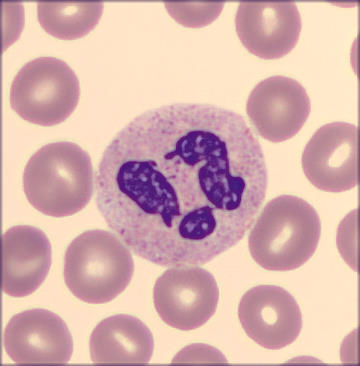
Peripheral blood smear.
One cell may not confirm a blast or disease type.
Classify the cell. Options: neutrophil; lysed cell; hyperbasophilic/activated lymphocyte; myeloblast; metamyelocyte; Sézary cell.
Neutrophil.